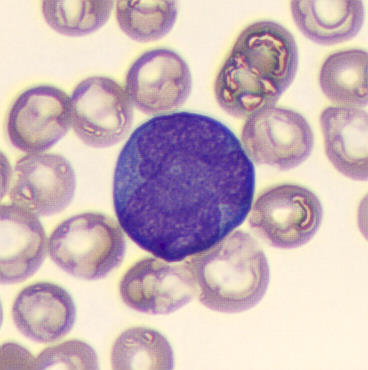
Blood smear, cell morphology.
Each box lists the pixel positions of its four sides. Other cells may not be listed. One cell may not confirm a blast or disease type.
Acute promyelocytic leukemia (AML-M3) cell: left=107, top=108, right=257, bottom=275